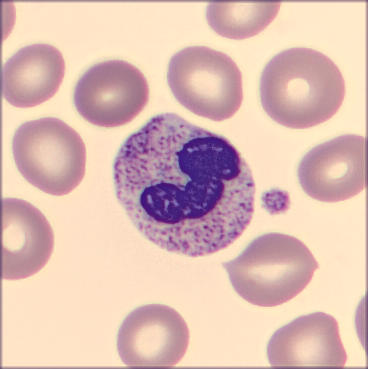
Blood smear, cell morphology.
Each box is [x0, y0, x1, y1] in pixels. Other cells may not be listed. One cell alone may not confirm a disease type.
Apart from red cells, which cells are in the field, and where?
Neutrophil: [110, 111, 254, 260]